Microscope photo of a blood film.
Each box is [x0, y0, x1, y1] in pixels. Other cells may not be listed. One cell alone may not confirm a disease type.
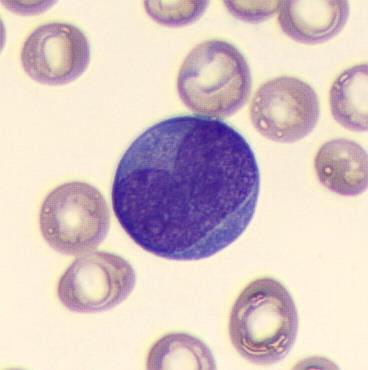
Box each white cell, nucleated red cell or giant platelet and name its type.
Acute promyelocytic leukemia (AML-M3) cell: [107, 110, 266, 264]